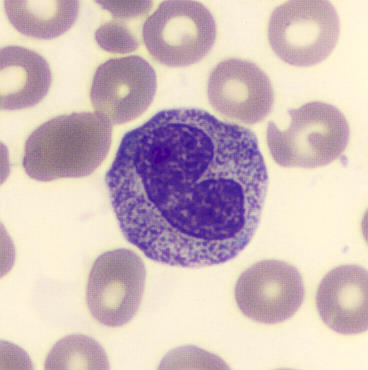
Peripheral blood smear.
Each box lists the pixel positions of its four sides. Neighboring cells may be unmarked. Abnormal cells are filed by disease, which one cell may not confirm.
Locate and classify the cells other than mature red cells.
Metamyelocyte: left=103, top=105, right=271, bottom=271